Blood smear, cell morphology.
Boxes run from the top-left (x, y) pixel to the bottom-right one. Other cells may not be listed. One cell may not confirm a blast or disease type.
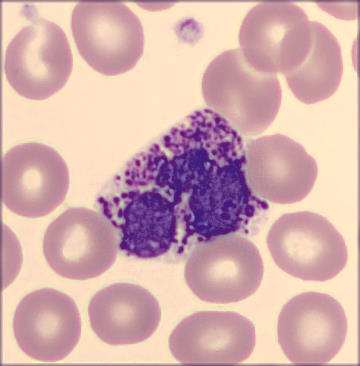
Basophil: (96, 108) to (265, 266)